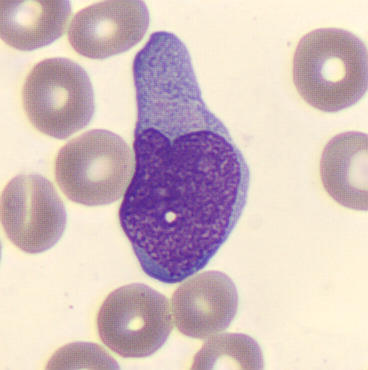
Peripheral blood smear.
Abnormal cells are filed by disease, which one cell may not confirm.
Cell type: myeloblast.